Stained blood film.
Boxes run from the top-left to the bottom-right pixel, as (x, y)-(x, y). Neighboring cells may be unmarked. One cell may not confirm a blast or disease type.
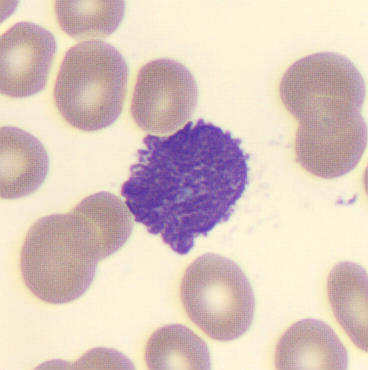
(122, 116)-(253, 255): lysed cell